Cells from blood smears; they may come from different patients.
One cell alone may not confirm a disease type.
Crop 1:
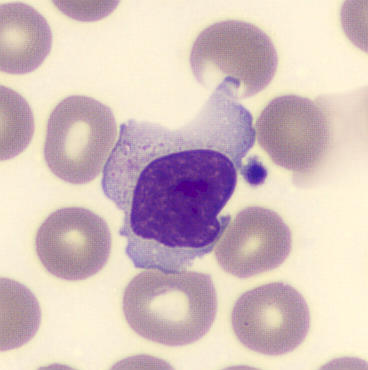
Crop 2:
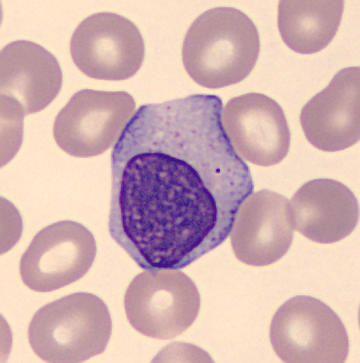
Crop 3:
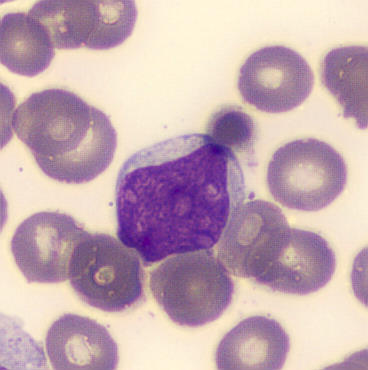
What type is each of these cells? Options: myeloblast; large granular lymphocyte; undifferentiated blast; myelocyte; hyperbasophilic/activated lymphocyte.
Crop 1: hyperbasophilic/activated lymphocyte
Crop 2: hyperbasophilic/activated lymphocyte
Crop 3: undifferentiated blast